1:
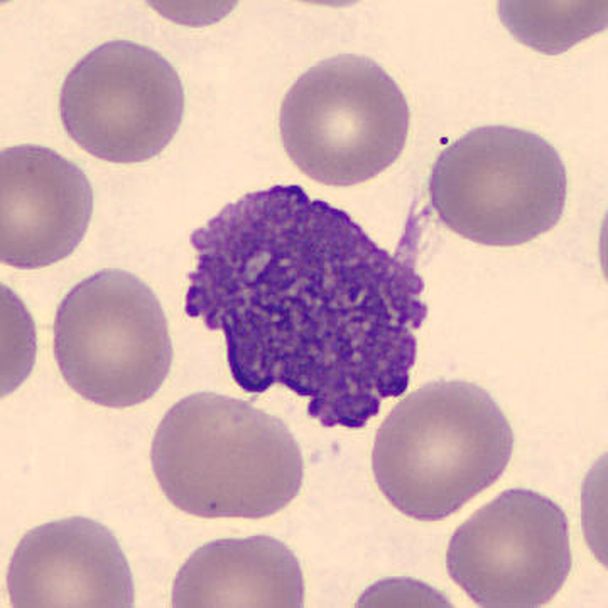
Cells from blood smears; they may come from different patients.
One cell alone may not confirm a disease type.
Lysed cell.
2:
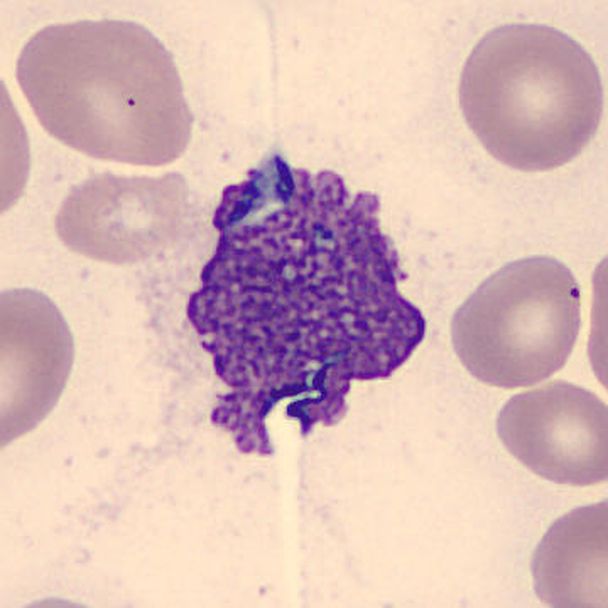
Lysed cell.
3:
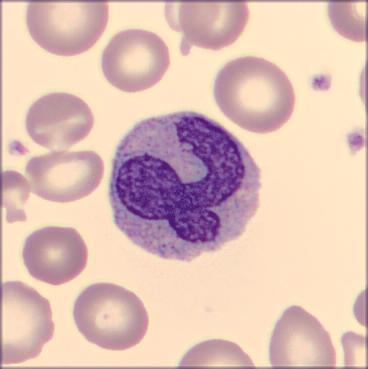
Monocyte.
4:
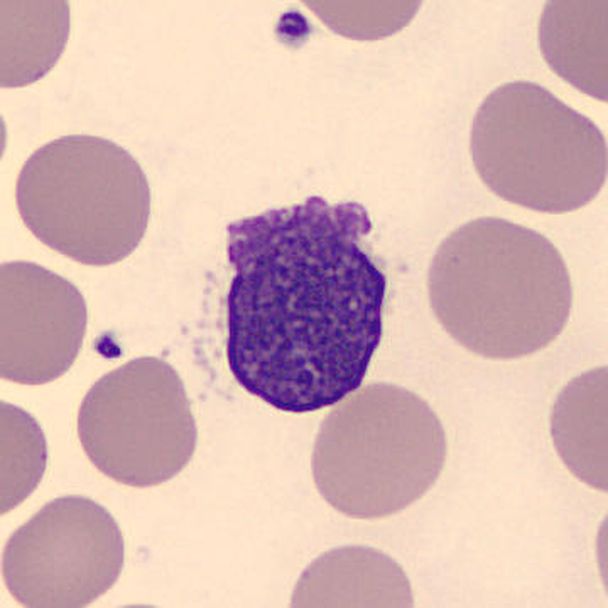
Lysed cell.